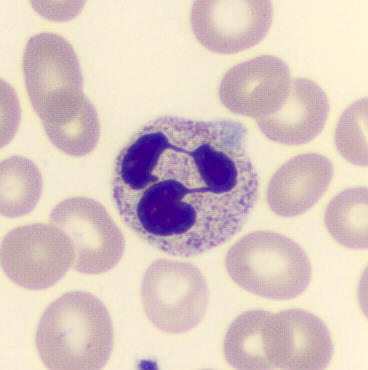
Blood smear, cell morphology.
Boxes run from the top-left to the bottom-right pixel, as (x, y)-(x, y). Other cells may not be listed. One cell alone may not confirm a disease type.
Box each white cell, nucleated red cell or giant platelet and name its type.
Neutrophil: (110, 111)-(260, 259)